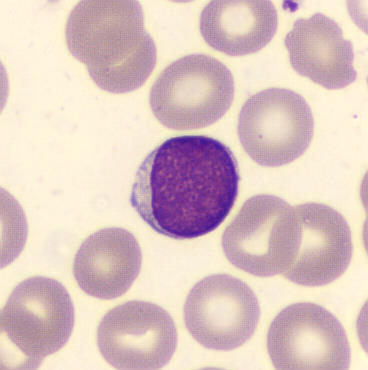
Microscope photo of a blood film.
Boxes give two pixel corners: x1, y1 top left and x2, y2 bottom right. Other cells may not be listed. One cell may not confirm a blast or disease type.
x1=129 y1=134 x2=241 y2=241: lymphocyte